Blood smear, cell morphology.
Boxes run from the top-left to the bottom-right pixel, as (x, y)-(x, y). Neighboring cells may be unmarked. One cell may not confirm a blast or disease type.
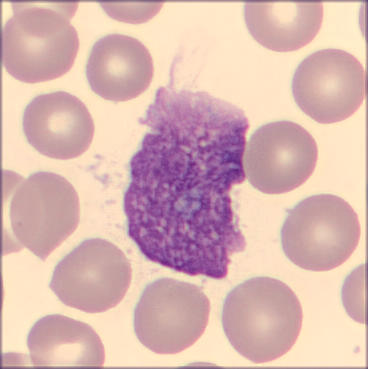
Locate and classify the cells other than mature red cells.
Lysed cell: (121, 87)-(251, 280)